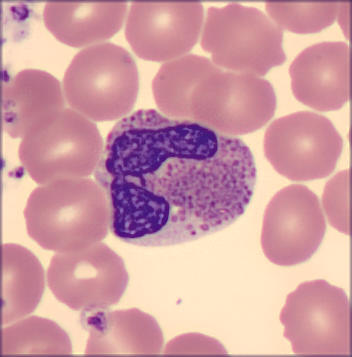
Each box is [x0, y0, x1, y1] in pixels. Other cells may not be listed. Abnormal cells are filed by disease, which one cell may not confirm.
Stained blood film.
[100, 105, 258, 249]: eosinophil